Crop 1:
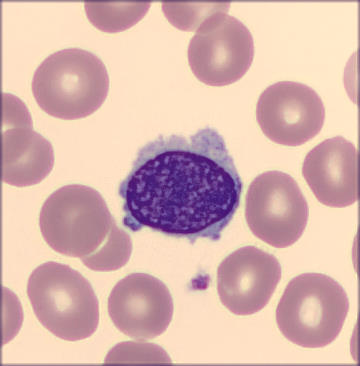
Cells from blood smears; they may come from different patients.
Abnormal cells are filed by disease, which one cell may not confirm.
Lymphocyte.
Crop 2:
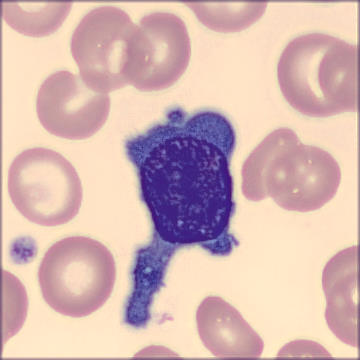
Large granular lymphocyte.